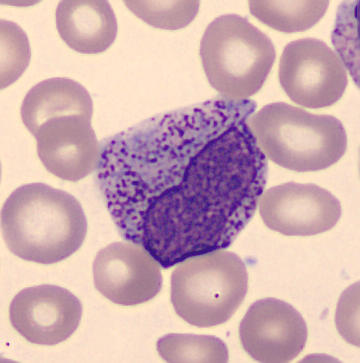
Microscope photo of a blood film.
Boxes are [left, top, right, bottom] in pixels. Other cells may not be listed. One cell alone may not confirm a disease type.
Metamyelocyte: [93, 96, 270, 271]